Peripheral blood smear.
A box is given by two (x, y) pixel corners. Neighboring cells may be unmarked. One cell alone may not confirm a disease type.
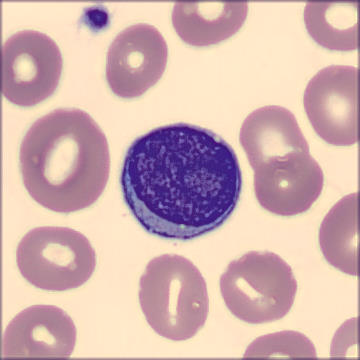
(119, 120)-(244, 243): mantle cell lymphoma cell